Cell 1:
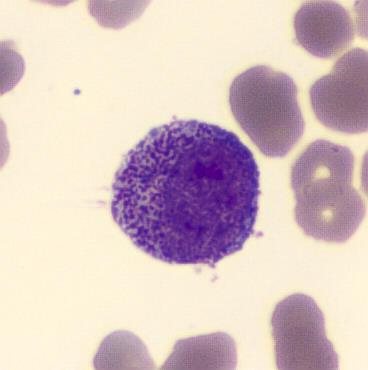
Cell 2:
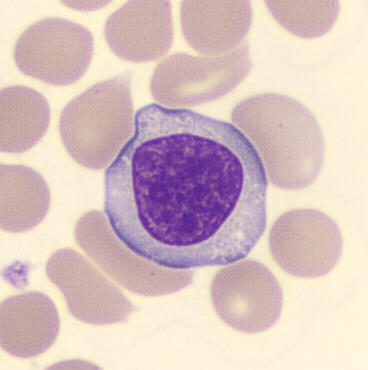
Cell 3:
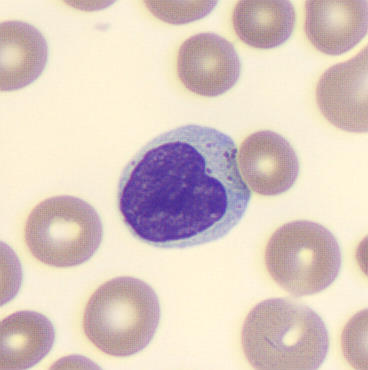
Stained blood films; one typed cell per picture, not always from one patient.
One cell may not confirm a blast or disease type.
Cell 1: acute promyelocytic leukemia (AML-M3) cell
Cell 2: hyperbasophilic/activated lymphocyte
Cell 3: large granular lymphocyte